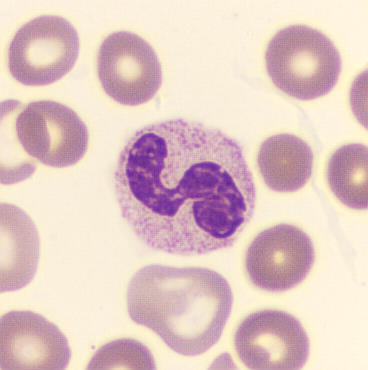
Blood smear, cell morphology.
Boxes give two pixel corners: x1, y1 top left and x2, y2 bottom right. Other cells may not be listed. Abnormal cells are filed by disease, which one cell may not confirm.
Neutrophil: x1=111 y1=116 x2=258 y2=261